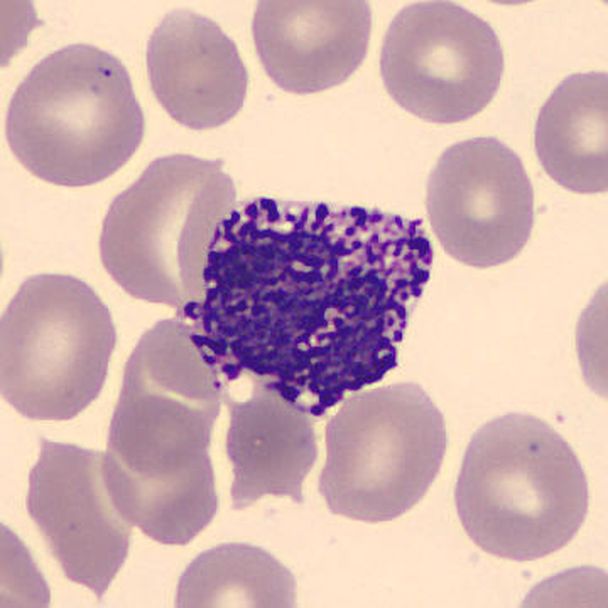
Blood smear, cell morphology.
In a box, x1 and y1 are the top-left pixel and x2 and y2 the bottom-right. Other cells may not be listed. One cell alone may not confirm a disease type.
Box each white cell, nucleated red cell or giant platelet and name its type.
Basophil: x1=179 y1=191 x2=437 y2=417